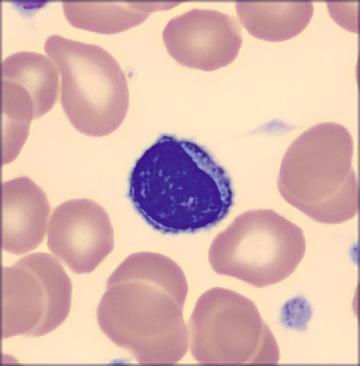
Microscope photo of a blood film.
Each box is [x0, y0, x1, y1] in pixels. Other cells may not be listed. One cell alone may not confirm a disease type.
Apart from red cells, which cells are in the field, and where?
Lymphocyte: [125, 132, 235, 237]